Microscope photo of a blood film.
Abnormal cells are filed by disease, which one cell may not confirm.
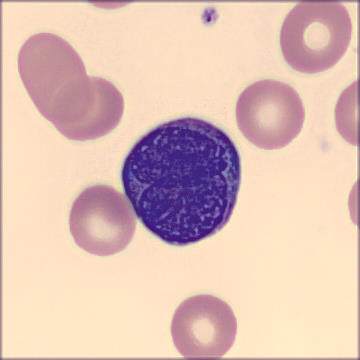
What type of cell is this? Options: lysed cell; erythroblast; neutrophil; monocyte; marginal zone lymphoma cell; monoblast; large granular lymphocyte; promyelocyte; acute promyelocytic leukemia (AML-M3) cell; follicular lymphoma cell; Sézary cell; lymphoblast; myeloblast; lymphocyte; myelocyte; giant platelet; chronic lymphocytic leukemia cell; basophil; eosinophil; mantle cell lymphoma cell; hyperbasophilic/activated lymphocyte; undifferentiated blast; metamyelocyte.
Acute promyelocytic leukemia (AML-M3) cell.